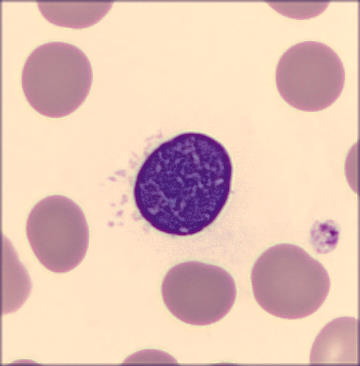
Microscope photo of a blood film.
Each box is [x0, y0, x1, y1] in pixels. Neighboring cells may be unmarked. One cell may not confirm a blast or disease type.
Lysed cell: [131, 129, 234, 238]